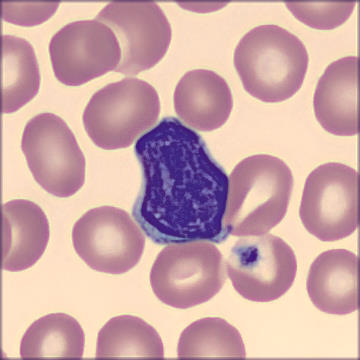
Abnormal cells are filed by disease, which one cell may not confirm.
Microscope photo of a blood film.
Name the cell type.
Chronic lymphocytic leukemia cell.